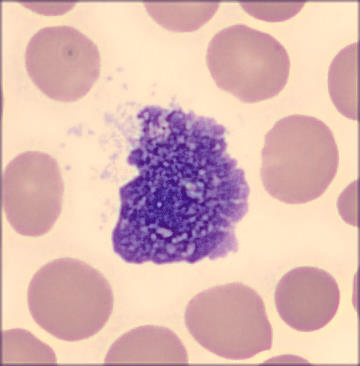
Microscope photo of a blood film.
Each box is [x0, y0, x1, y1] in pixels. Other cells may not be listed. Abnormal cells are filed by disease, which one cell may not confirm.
[107, 104, 248, 267]: lysed cell